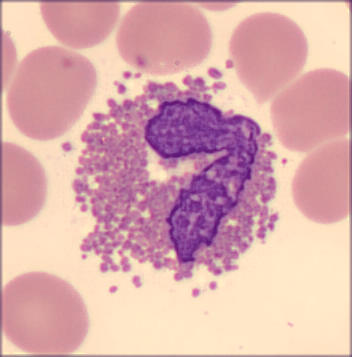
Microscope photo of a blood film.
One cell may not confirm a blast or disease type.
Eosinophil.